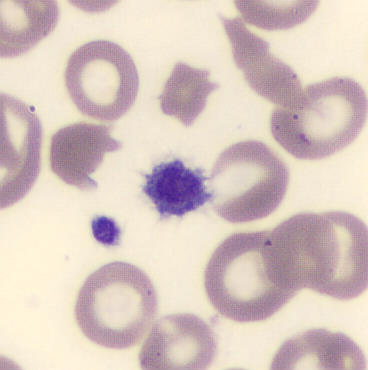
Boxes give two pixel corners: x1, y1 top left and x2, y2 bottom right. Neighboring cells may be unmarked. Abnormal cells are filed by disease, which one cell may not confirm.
Microscope photo of a blood film.
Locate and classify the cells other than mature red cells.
Giant platelet: x1=139 y1=157 x2=213 y2=220